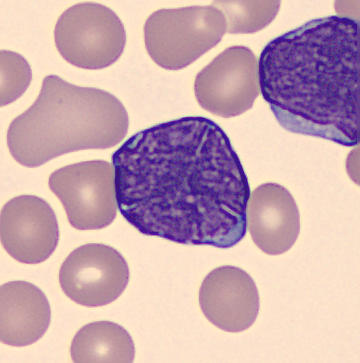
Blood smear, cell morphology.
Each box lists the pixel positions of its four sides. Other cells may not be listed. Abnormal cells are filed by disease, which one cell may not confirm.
Lymphoblast: left=110, top=115, right=251, bottom=249
Lymphoblast: left=260, top=0, right=345, bottom=146